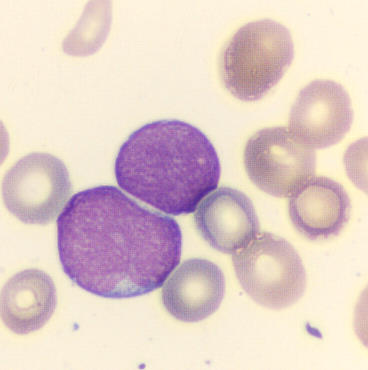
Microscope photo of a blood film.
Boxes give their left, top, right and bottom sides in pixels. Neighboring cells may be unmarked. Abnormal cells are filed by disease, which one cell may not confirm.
left=54, top=183, right=184, bottom=301: lymphoblast
left=111, top=115, right=223, bottom=216: lymphoblast